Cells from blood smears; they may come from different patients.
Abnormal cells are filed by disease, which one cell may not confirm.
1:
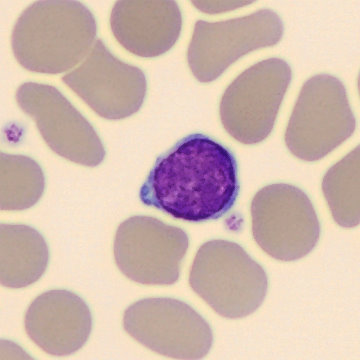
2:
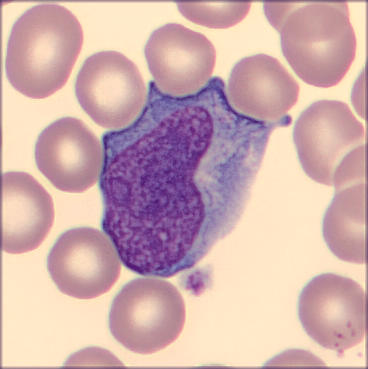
1: lymphocyte
2: hyperbasophilic/activated lymphocyte